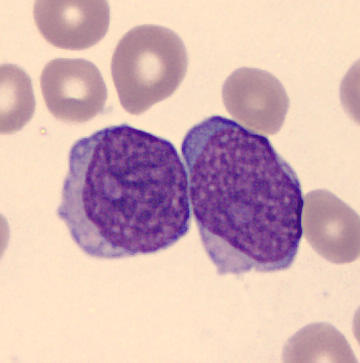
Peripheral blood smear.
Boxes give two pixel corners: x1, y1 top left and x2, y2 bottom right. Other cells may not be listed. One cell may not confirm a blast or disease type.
Lymphoblast: x1=55 y1=121 x2=190 y2=260
Lymphoblast: x1=180 y1=115 x2=305 y2=276